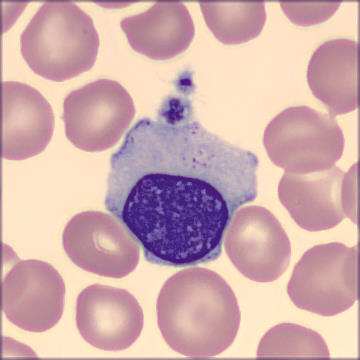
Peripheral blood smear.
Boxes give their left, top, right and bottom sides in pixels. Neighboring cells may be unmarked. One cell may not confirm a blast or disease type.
left=103, top=114, right=256, bottom=268: large granular lymphocyte